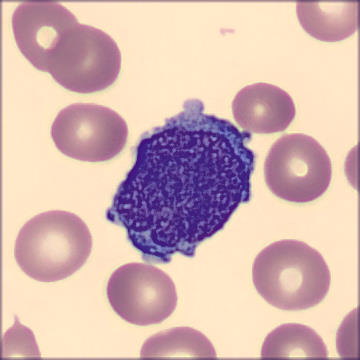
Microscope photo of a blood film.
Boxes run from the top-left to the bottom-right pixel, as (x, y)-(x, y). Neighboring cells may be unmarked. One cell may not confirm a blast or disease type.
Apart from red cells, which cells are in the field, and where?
Acute promyelocytic leukemia (AML-M3) cell: (106, 102)-(256, 263)